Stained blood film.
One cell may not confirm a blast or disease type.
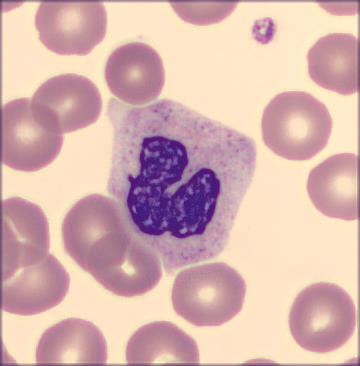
Neutrophil.